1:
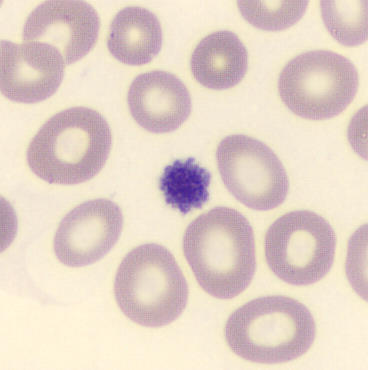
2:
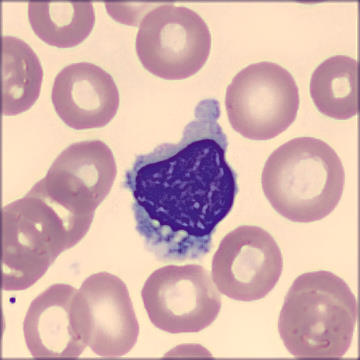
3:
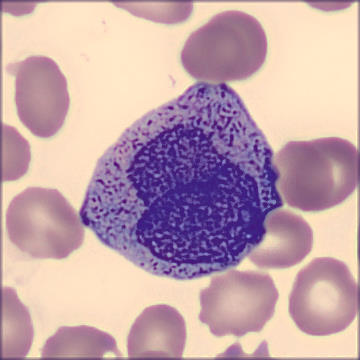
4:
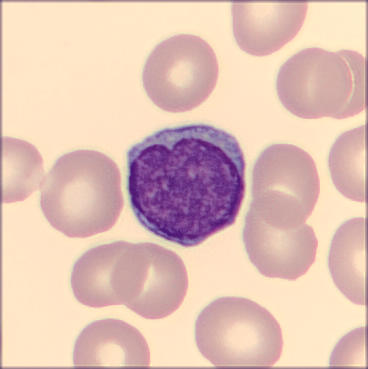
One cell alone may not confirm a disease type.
Cells from blood smears; they may come from different patients.
1: giant platelet
2: large granular lymphocyte
3: acute promyelocytic leukemia (AML-M3) cell
4: lymphocyte